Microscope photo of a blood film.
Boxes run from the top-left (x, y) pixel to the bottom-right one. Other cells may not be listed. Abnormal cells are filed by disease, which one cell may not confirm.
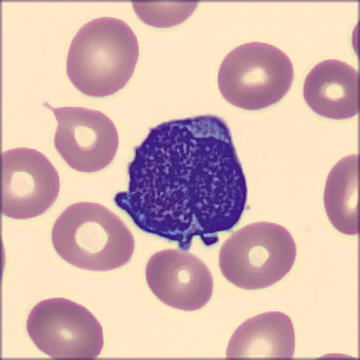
Acute promyelocytic leukemia (AML-M3) cell: (115, 113) to (251, 249)